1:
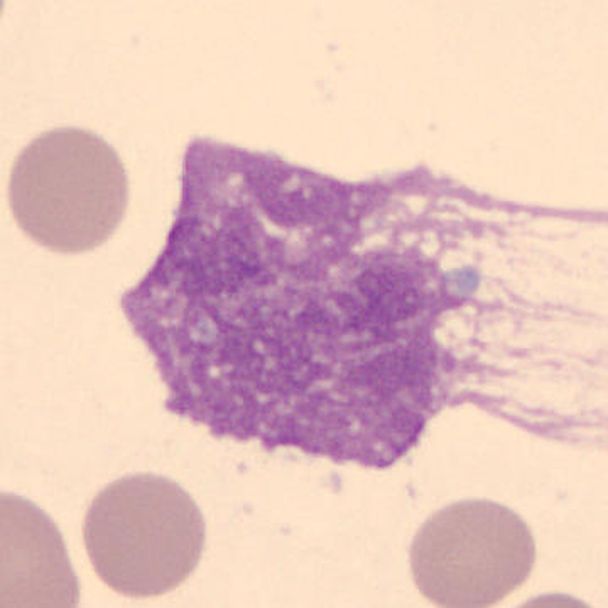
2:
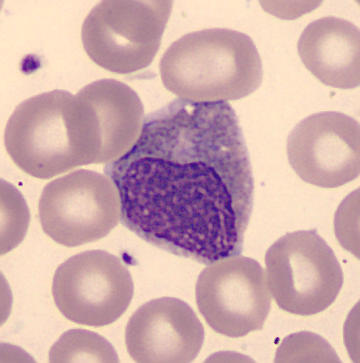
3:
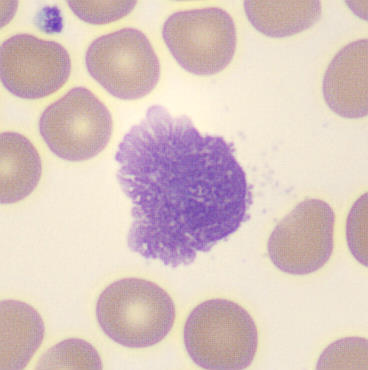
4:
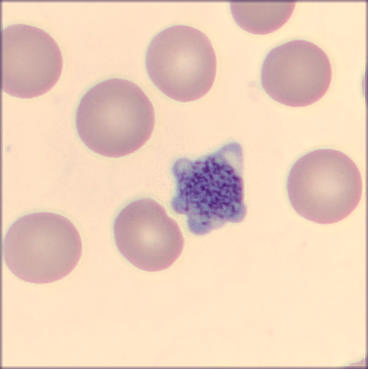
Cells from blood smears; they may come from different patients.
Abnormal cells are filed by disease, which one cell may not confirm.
1: lysed cell
2: myelocyte
3: lysed cell
4: giant platelet